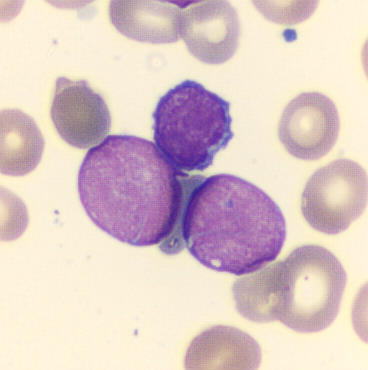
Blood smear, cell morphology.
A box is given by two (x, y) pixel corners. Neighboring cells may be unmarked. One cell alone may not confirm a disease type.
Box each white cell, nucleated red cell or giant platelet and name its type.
Lymphoblast: (76, 134)-(182, 248)
Lymphocyte: (146, 72)-(231, 151)
Lymphoblast: (179, 171)-(288, 275)
3 cells are marked: lymphoblast (2) and lymphocyte (1).